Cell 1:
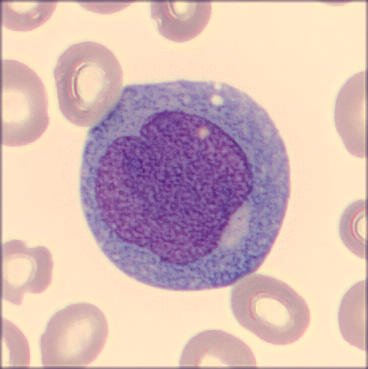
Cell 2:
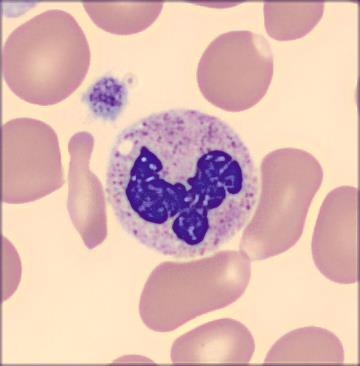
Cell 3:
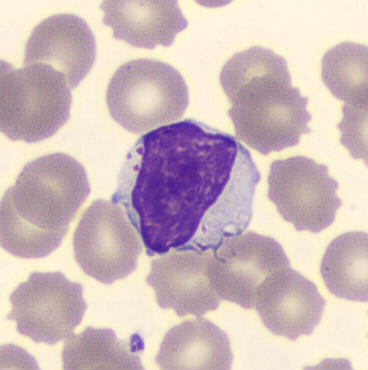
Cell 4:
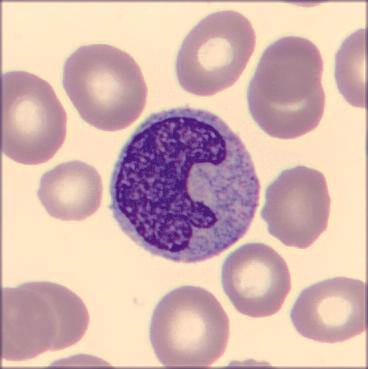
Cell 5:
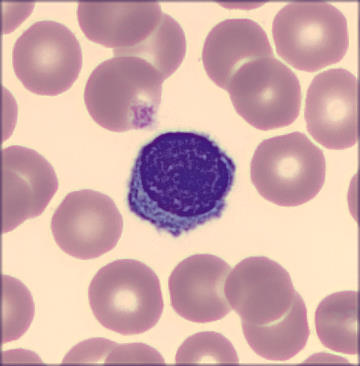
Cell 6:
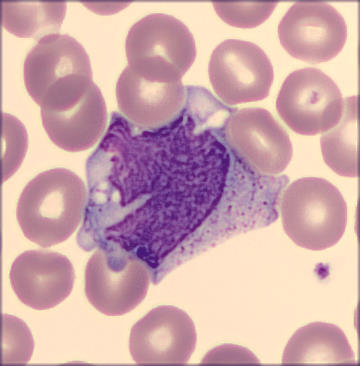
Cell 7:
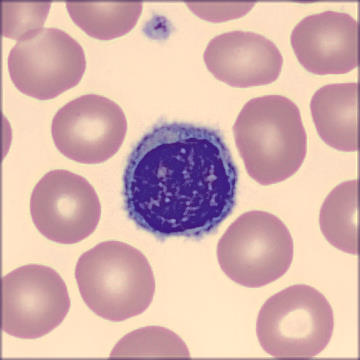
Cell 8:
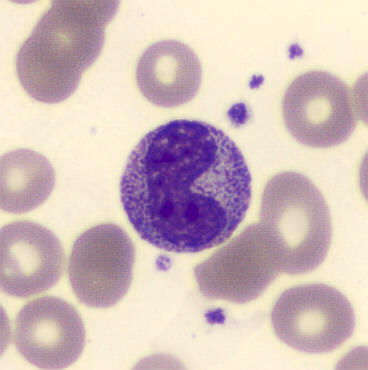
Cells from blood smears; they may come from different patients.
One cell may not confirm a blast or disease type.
Cell 1: monoblast
Cell 2: neutrophil
Cell 3: large granular lymphocyte
Cell 4: monocyte
Cell 5: lymphocyte
Cell 6: monocyte
Cell 7: large granular lymphocyte
Cell 8: metamyelocyte